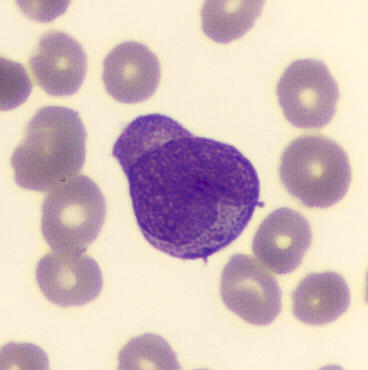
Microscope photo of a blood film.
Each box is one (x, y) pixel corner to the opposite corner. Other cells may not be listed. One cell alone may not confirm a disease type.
(116, 120) to (262, 262): acute promyelocytic leukemia (AML-M3) cell